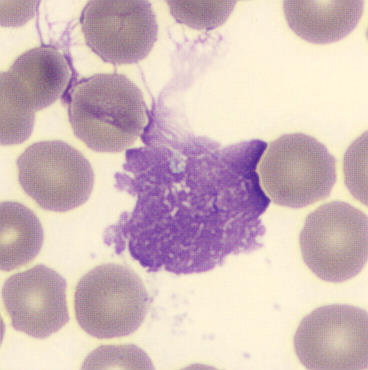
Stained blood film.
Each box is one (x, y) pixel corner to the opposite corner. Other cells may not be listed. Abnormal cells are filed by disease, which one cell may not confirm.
(102, 115) to (268, 279): lysed cell